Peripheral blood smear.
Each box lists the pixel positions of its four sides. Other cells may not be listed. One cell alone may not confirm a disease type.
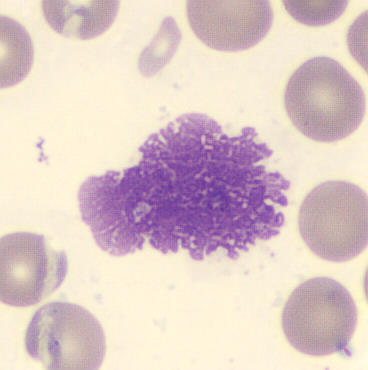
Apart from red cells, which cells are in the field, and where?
Lysed cell: left=78, top=110, right=291, bottom=265